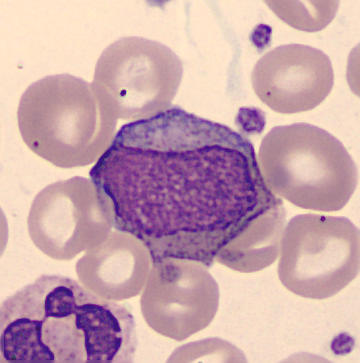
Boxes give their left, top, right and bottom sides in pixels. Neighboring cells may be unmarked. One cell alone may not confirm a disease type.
Blood smear, cell morphology.
Monocyte: left=91, top=105, right=278, bottom=271